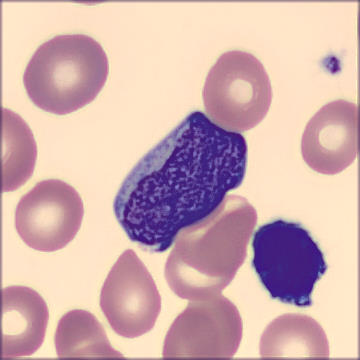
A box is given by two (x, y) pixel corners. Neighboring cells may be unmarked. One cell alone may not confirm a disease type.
Peripheral blood smear.
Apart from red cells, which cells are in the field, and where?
Undifferentiated blast: (113, 111)-(252, 253)
Lymphocyte: (249, 213)-(318, 301)